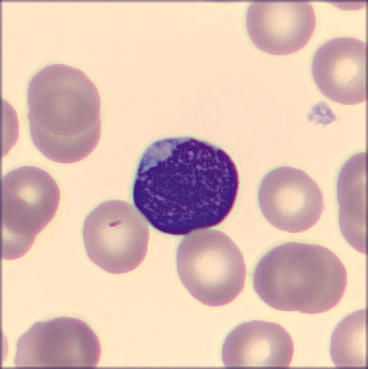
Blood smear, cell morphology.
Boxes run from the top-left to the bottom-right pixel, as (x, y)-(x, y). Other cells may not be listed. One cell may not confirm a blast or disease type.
(129, 134)-(240, 237): lymphoblast